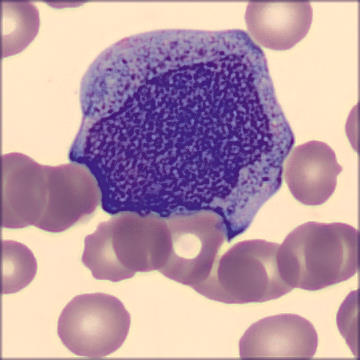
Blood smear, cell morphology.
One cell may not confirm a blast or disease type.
This is an acute promyelocytic leukemia (AML-M3) cell.